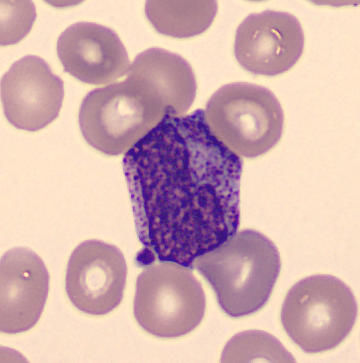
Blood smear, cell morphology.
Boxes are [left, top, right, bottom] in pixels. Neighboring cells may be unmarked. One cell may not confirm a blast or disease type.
Myelocyte: [121, 110, 243, 269]